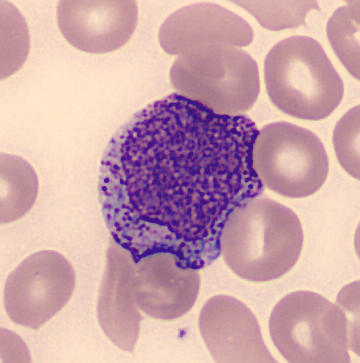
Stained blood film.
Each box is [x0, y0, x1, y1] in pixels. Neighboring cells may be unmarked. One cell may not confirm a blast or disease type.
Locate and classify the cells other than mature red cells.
Promyelocyte: [94, 91, 260, 297]